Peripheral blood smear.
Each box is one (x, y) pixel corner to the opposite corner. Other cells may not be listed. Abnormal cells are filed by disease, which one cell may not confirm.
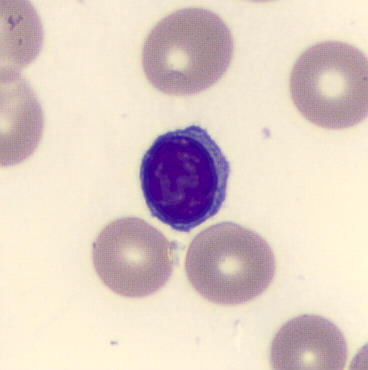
Lymphocyte: (135, 121) to (232, 232)